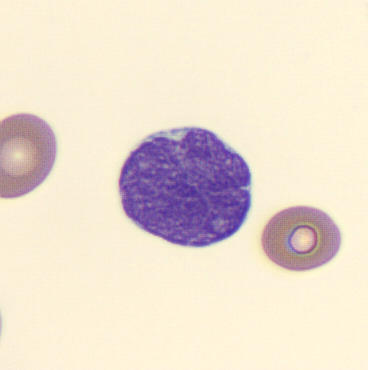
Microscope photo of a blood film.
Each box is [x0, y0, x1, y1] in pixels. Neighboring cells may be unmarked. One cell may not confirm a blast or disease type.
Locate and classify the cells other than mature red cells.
Mantle cell lymphoma cell: [116, 122, 257, 251]